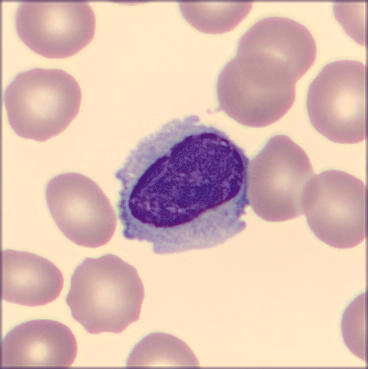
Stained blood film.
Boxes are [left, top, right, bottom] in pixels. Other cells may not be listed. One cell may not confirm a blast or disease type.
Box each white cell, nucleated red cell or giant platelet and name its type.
Lymphocyte: [114, 115, 250, 257]